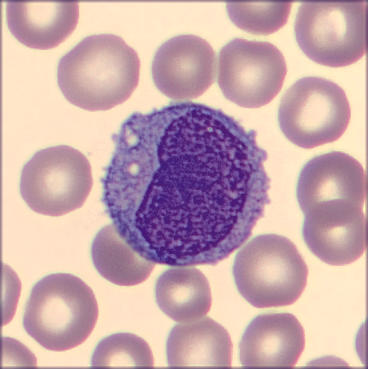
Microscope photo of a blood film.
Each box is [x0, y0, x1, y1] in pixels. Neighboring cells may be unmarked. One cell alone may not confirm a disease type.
Monocyte: [99, 98, 271, 267]